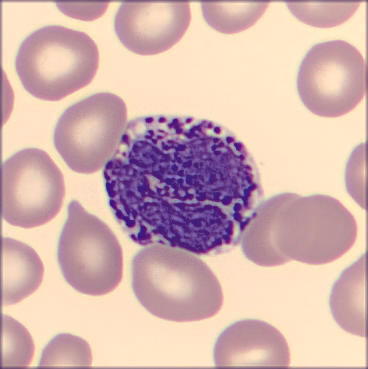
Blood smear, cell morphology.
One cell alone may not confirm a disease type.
Classified as a basophil.